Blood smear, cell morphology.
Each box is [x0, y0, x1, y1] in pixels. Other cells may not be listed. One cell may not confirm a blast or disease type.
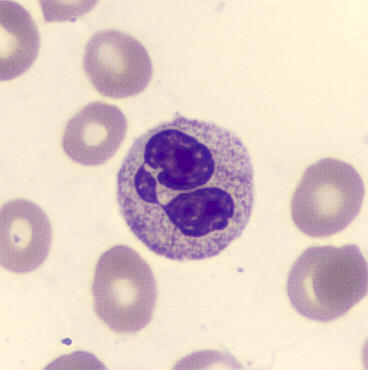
Neutrophil: [114, 114, 258, 264]